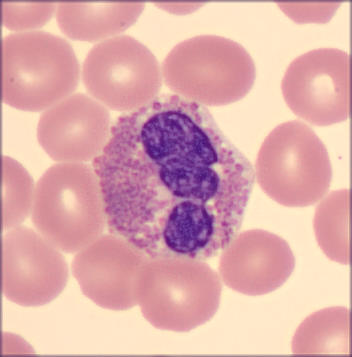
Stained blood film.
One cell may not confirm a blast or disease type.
Classified as an eosinophil.